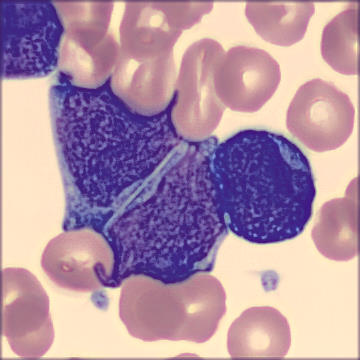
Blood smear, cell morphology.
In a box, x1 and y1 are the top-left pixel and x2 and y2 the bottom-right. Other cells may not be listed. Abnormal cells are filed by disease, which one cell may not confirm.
x1=212 y1=124 x2=316 y2=245: lymphoblast